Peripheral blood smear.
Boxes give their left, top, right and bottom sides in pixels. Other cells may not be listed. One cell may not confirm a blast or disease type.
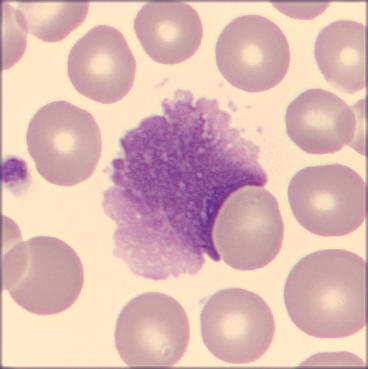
Lysed cell: left=101, top=94, right=263, bottom=282